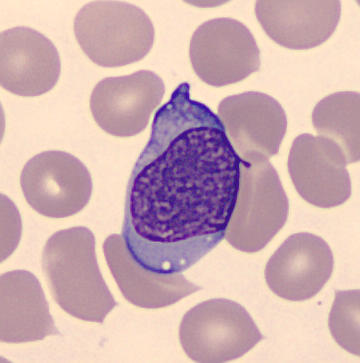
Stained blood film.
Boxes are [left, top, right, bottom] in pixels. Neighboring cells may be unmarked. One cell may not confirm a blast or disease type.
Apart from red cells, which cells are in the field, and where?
Hyperbasophilic/activated lymphocyte: [121, 85, 241, 285]